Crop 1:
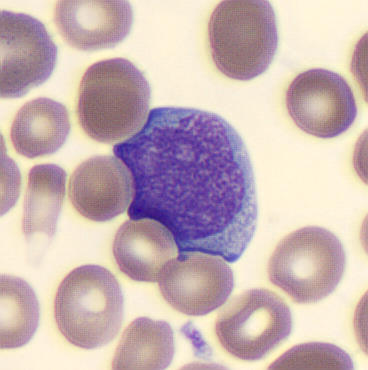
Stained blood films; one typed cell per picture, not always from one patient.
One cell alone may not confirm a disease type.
Undifferentiated blast.
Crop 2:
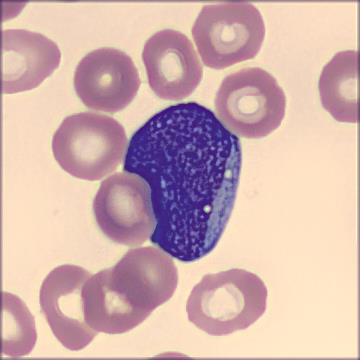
Undifferentiated blast.